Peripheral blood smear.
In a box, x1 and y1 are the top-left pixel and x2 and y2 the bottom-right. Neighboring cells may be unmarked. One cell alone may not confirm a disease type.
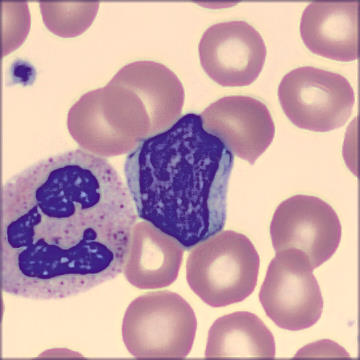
Chronic lymphocytic leukemia cell: x1=125 y1=114 x2=235 y2=250